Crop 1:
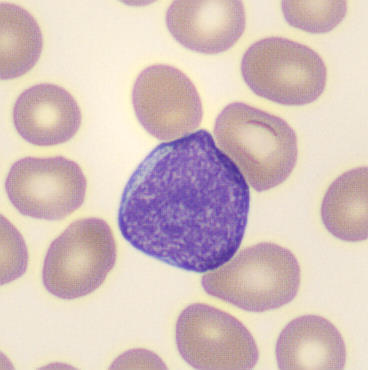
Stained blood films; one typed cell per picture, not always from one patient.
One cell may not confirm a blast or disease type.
Undifferentiated blast.
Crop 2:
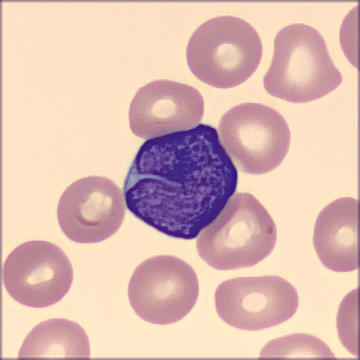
Undifferentiated blast.
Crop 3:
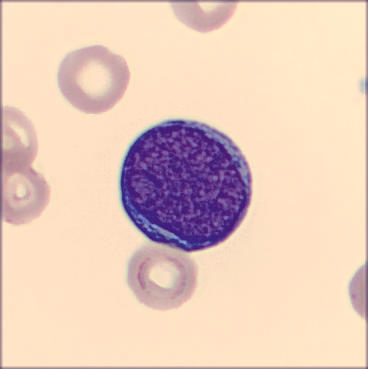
Lymphoblast.